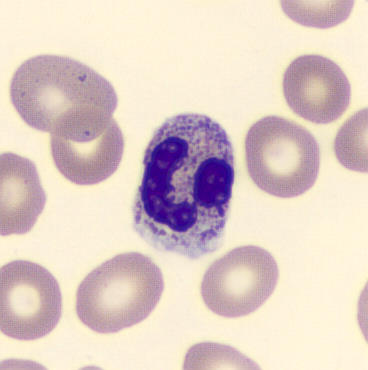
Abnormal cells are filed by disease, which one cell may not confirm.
Stained blood film.
Neutrophil.